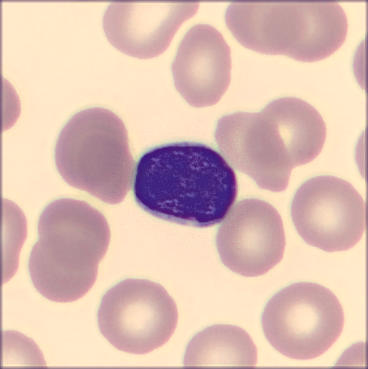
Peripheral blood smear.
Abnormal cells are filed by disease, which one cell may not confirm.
Chronic lymphocytic leukemia cell.